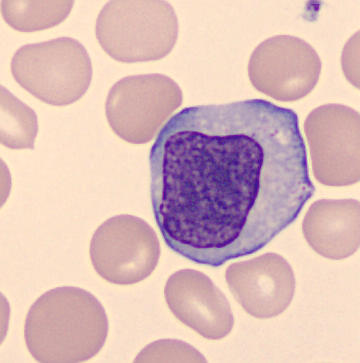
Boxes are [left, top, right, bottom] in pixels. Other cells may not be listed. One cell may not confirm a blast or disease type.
Microscope photo of a blood film.
Hyperbasophilic/activated lymphocyte: [147, 97, 311, 267]